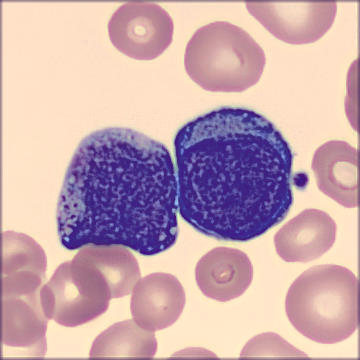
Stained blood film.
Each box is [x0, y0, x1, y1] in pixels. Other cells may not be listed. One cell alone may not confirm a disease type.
Lymphoblast: [31, 116, 183, 265]
Lymphoblast: [173, 103, 294, 242]